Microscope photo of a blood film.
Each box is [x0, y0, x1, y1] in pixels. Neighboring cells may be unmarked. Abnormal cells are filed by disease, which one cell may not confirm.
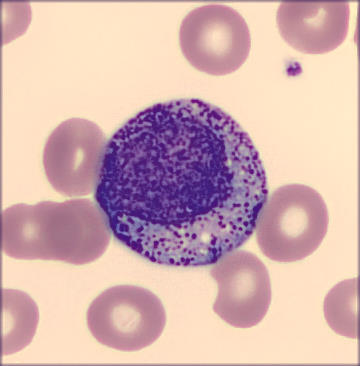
[91, 97, 269, 270]: myelocyte